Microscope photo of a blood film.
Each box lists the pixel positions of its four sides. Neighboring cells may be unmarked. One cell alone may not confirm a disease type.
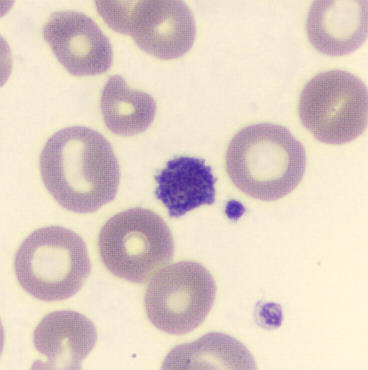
Giant platelet: left=153, top=153, right=217, bottom=218